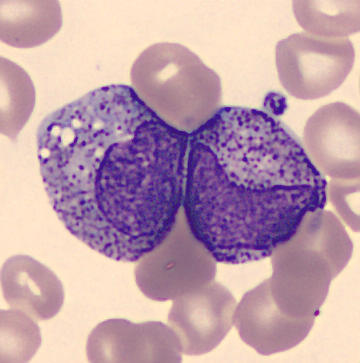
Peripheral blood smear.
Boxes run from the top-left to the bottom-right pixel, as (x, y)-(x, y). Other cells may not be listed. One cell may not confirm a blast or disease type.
Promyelocyte: (36, 82)-(190, 264)
Promyelocyte: (180, 105)-(325, 265)